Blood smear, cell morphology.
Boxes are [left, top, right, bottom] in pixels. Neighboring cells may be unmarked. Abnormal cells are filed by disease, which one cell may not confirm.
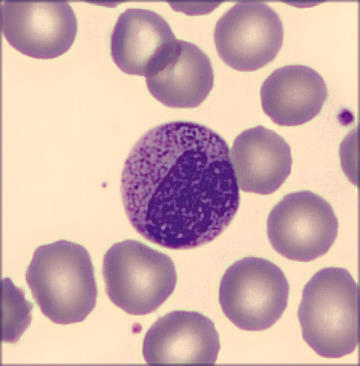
[118, 119, 241, 251]: myelocyte